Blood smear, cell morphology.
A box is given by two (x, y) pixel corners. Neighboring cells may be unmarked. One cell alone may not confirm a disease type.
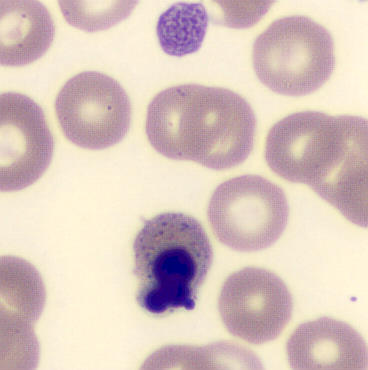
Erythroblast: (107, 198)-(233, 326)
Giant platelet: (133, 0)-(216, 95)